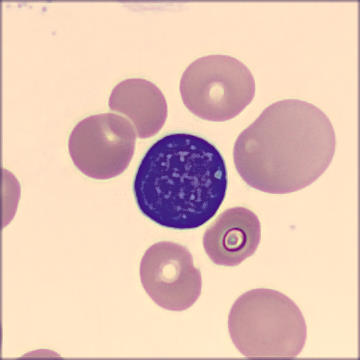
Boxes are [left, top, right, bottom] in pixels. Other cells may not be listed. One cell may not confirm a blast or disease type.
Stained blood film.
[131, 130, 229, 230]: lymphoblast